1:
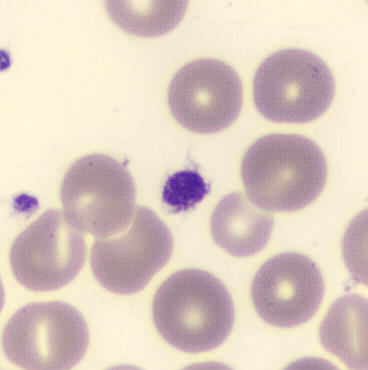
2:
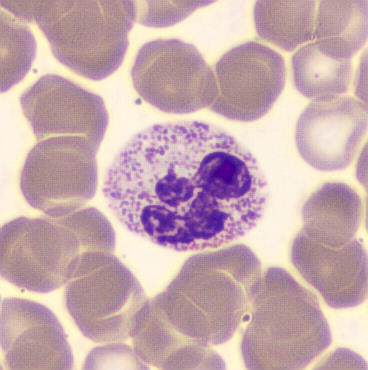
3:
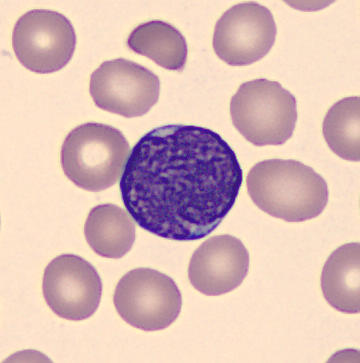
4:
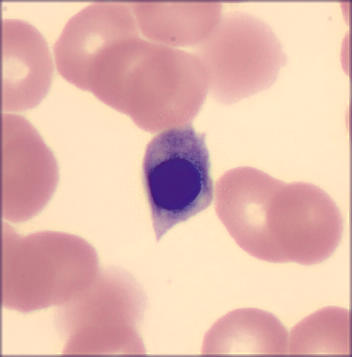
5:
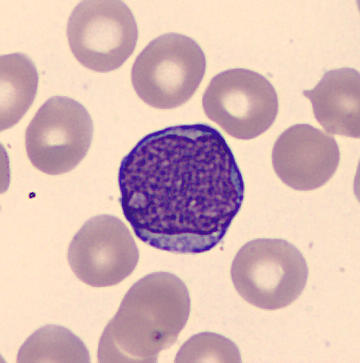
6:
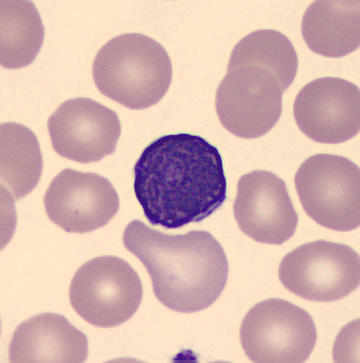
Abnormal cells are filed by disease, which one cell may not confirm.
Separate pictures from peripheral blood smears.
1: giant platelet
2: neutrophil
3: lymphoblast
4: erythroblast
5: lymphoblast
6: Sézary cell